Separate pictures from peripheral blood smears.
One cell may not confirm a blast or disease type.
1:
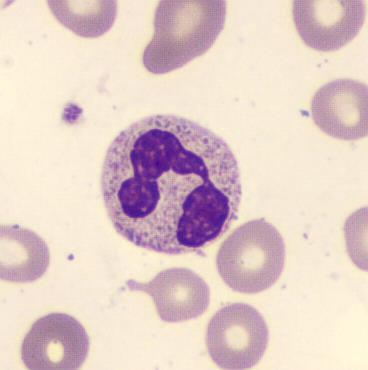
Neutrophil.
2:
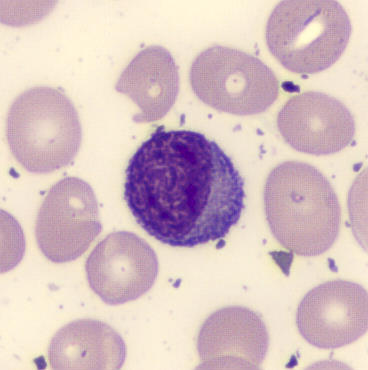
Lymphoblast.
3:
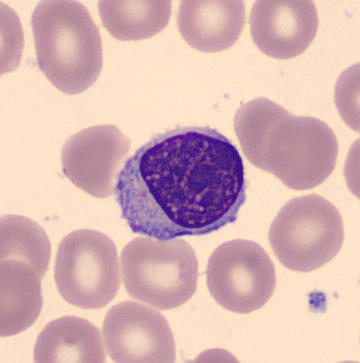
Lymphocyte.
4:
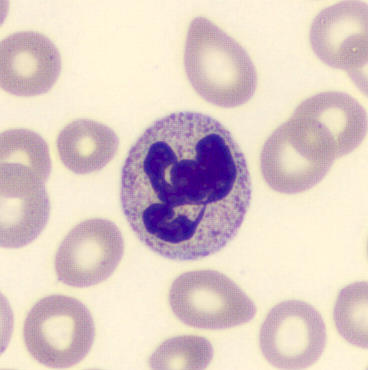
Neutrophil.